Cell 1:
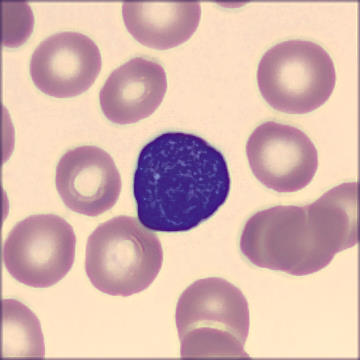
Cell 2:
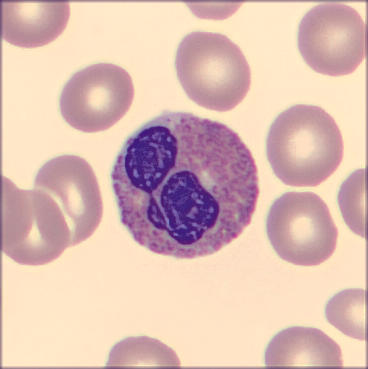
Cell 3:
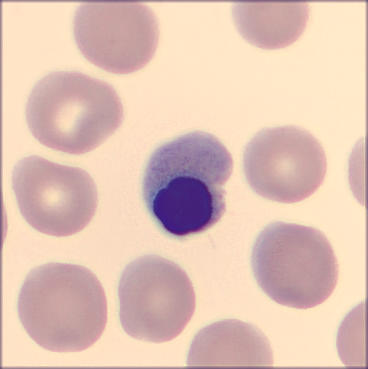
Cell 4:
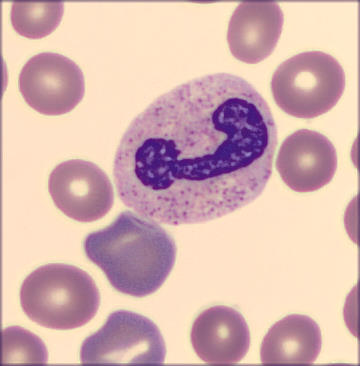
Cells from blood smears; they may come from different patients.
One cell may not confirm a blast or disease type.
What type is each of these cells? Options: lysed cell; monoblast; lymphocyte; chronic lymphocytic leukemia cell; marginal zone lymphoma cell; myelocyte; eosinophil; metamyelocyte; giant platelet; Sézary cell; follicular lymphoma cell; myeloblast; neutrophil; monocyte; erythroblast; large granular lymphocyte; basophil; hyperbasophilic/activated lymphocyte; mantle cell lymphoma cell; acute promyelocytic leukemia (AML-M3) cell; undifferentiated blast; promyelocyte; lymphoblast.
Cell 1: undifferentiated blast
Cell 2: eosinophil
Cell 3: erythroblast
Cell 4: neutrophil